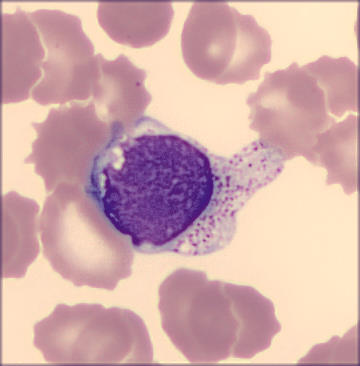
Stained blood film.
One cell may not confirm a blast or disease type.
Classified as a large granular lymphocyte.